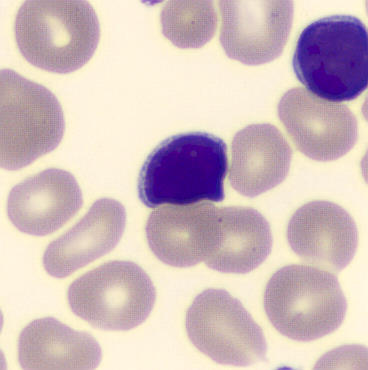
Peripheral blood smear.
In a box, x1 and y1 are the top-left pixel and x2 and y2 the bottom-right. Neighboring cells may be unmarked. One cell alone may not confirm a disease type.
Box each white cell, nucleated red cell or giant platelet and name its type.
Chronic lymphocytic leukemia cell: x1=132 y1=128 x2=231 y2=208
Chronic lymphocytic leukemia cell: x1=289 y1=11 x2=368 y2=102